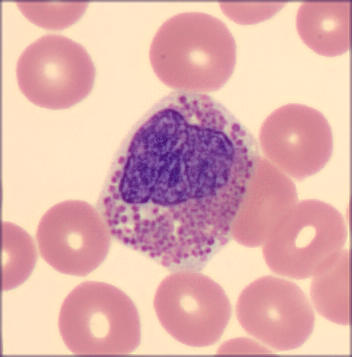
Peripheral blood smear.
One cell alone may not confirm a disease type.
The cell is an eosinophil.